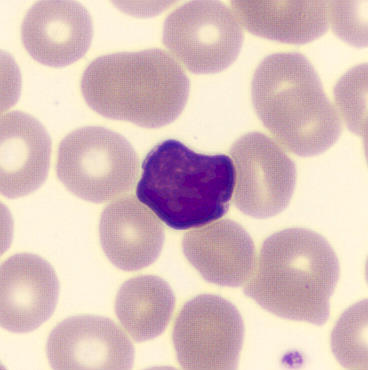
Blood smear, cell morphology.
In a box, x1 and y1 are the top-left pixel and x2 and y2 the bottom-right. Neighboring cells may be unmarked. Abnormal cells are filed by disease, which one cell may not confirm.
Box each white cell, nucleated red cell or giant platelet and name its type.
Follicular lymphoma cell: x1=136 y1=136 x2=236 y2=229